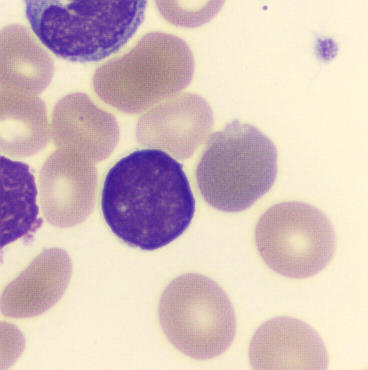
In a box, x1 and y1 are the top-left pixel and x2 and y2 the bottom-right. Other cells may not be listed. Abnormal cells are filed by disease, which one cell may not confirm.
Blood smear, cell morphology.
x1=100 y1=146 x2=196 y2=250: lymphocyte